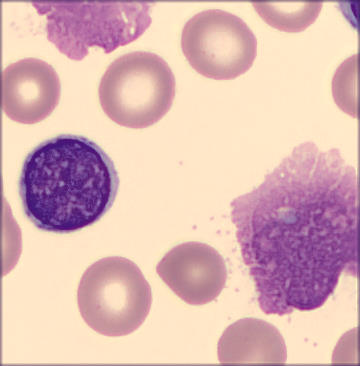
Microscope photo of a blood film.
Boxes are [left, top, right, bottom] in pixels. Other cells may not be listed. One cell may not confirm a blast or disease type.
[17, 133, 119, 234]: chronic lymphocytic leukemia cell
[230, 131, 360, 292]: lysed cell